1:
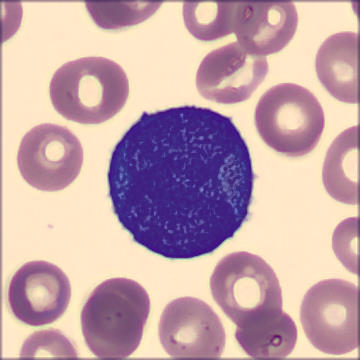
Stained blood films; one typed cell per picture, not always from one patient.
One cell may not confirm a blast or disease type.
Acute promyelocytic leukemia (AML-M3) cell.
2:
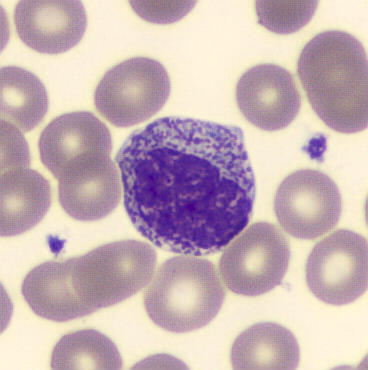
Myelocyte.
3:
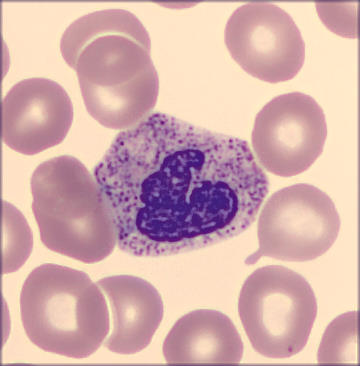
Neutrophil.
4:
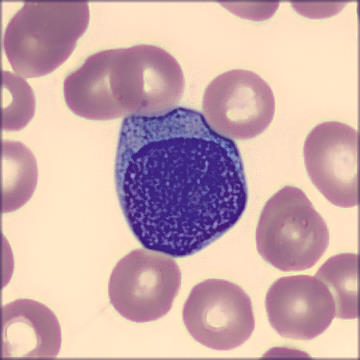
Myeloblast.